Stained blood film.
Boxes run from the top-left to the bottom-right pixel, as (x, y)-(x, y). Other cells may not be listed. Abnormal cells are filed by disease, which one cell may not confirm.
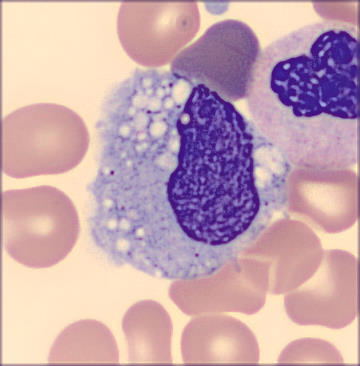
(86, 62)-(280, 281): monocyte